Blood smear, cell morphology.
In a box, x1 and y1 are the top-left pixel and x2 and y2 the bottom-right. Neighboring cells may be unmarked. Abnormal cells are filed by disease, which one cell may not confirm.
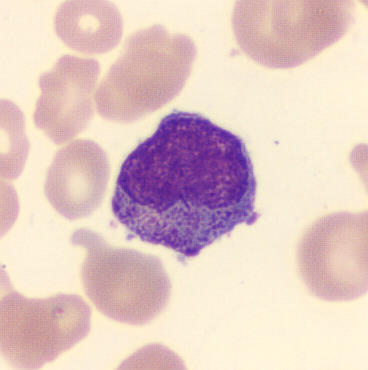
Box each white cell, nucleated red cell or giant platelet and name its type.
Acute promyelocytic leukemia (AML-M3) cell: x1=110 y1=106 x2=260 y2=258